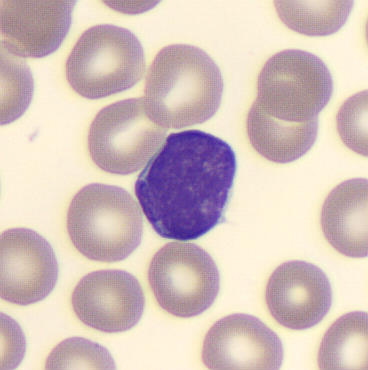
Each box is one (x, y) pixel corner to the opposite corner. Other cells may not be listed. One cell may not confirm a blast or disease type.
Peripheral blood smear.
(133, 126) to (240, 241): follicular lymphoma cell